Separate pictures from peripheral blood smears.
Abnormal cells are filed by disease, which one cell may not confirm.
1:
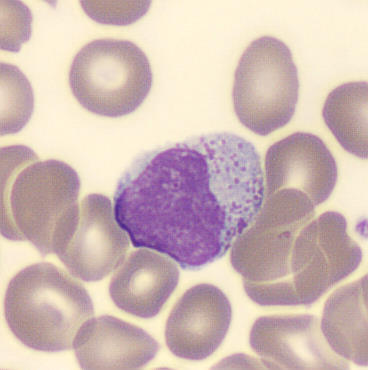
Large granular lymphocyte.
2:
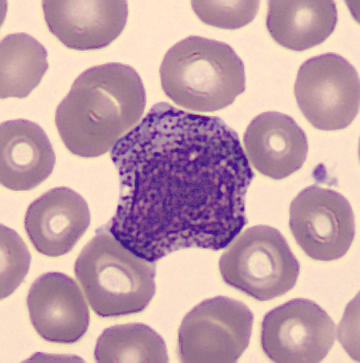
Promyelocyte.
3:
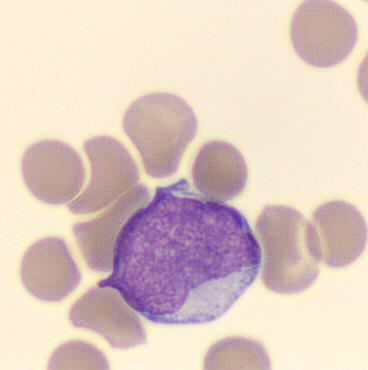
Undifferentiated blast.
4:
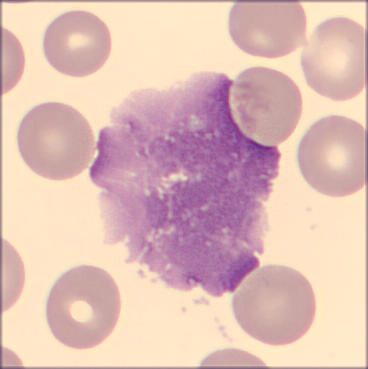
Lysed cell.